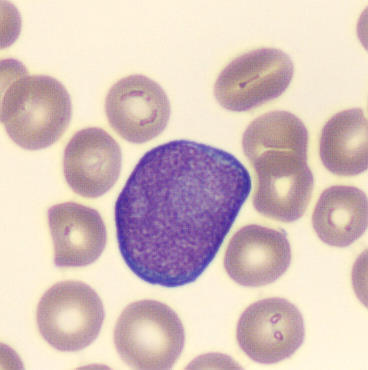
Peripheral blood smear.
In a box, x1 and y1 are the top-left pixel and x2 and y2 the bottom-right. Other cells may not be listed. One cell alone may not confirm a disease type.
x1=110 y1=136 x2=251 y2=290: undifferentiated blast